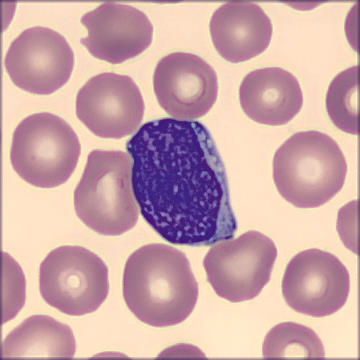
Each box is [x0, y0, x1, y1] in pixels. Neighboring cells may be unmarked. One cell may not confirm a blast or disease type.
Microscope photo of a blood film.
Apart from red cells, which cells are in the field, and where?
Lymphoblast: [125, 115, 238, 247]